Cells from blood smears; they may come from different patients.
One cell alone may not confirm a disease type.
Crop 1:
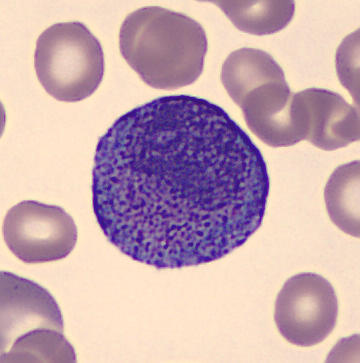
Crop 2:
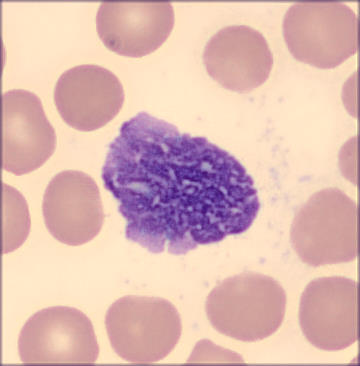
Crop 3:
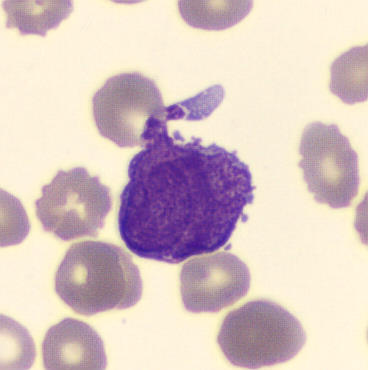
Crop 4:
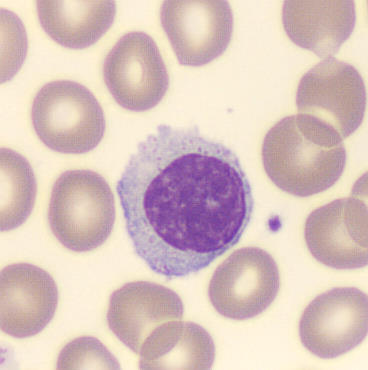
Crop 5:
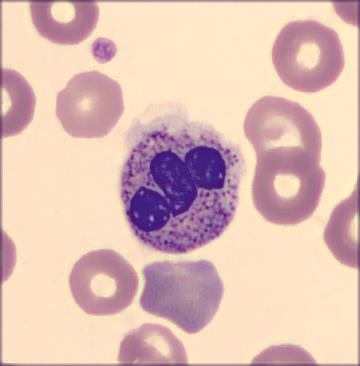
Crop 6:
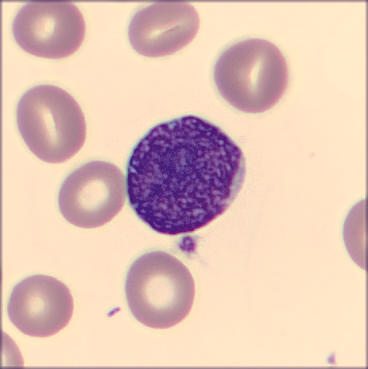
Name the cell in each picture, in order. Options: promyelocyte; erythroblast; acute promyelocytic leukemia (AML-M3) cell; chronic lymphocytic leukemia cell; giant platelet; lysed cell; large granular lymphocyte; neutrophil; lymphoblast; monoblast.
Crop 1: acute promyelocytic leukemia (AML-M3) cell
Crop 2: lysed cell
Crop 3: acute promyelocytic leukemia (AML-M3) cell
Crop 4: large granular lymphocyte
Crop 5: neutrophil
Crop 6: lymphoblast